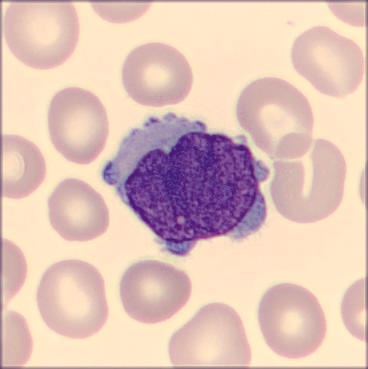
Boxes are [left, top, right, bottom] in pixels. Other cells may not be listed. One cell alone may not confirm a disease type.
Blood smear, cell morphology.
[99, 108, 265, 258]: Sézary cell